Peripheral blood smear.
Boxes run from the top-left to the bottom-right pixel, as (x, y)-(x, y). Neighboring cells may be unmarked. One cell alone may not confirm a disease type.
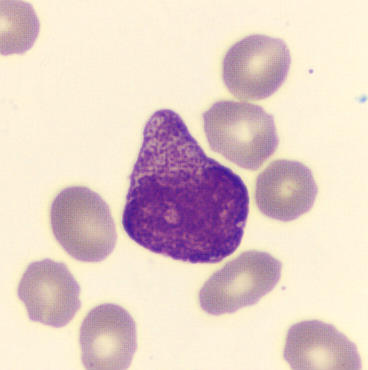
(118, 108)-(252, 267): acute promyelocytic leukemia (AML-M3) cell